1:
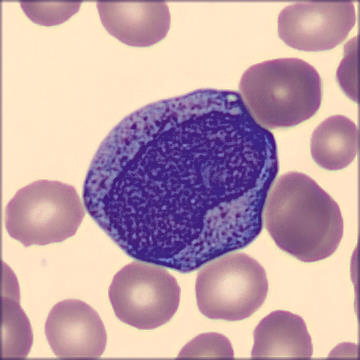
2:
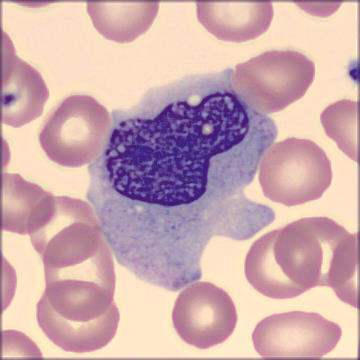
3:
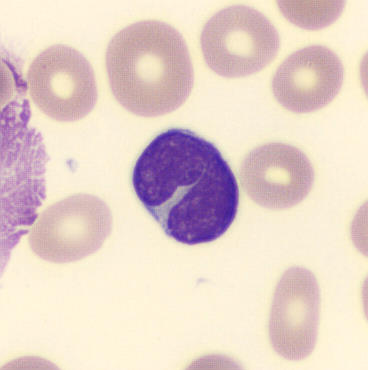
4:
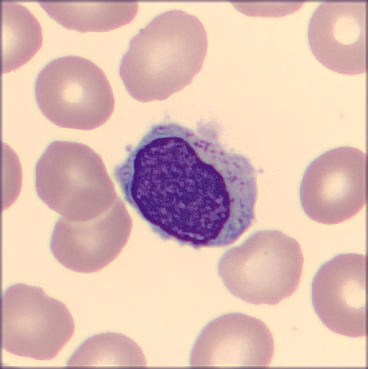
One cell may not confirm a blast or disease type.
Cells from blood smears; they may come from different patients.
1: acute promyelocytic leukemia (AML-M3) cell
2: monocyte
3: mantle cell lymphoma cell
4: large granular lymphocyte